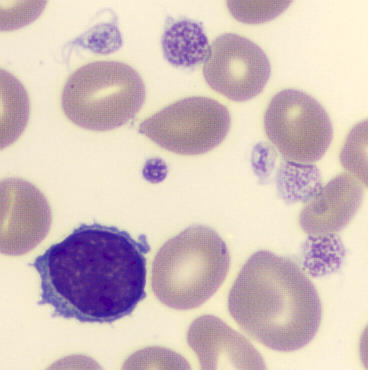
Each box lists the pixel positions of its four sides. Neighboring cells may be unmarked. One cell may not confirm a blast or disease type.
Microscope photo of a blood film.
left=6, top=222, right=168, bottom=340: lymphocyte
left=141, top=0, right=257, bottom=101: giant platelet